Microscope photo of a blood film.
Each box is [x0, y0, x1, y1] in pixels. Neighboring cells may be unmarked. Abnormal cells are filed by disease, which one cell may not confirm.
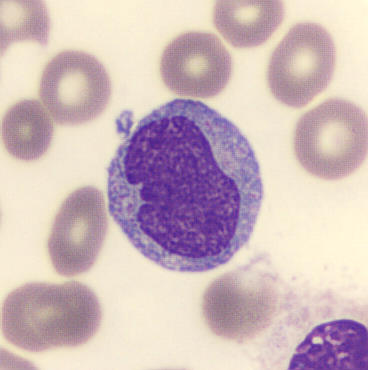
Monocyte: [103, 98, 268, 276]